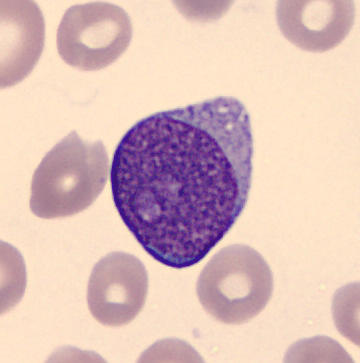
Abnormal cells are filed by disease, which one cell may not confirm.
Stained blood film.
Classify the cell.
This is a lymphoblast.